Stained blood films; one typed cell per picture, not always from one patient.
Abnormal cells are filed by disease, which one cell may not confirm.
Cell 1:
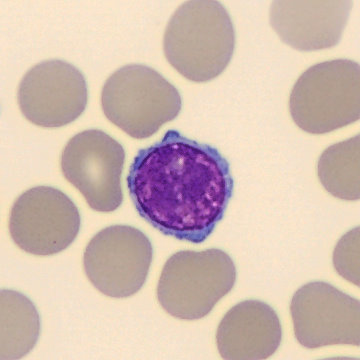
Lymphocyte.
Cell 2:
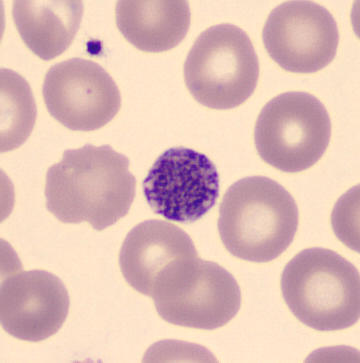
Giant platelet.
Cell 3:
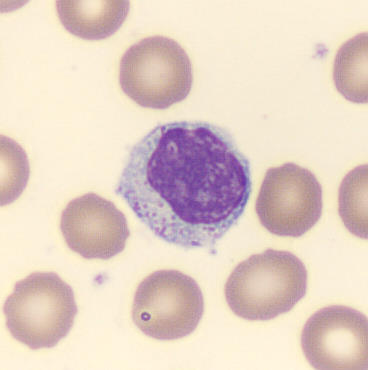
Large granular lymphocyte.